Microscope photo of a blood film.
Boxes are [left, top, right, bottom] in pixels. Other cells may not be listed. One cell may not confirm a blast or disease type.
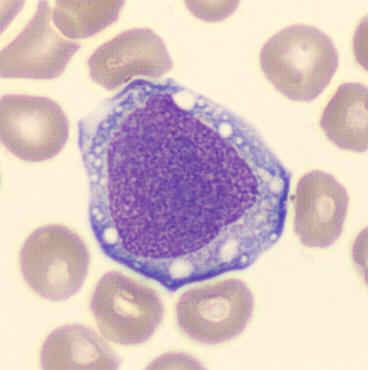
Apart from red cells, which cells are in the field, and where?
Monoblast: [77, 72, 295, 287]